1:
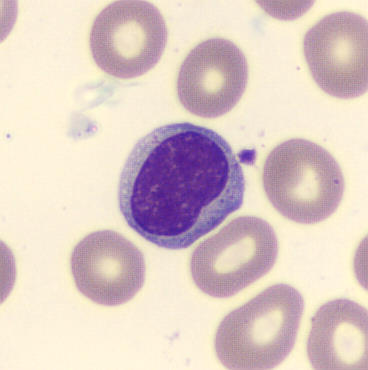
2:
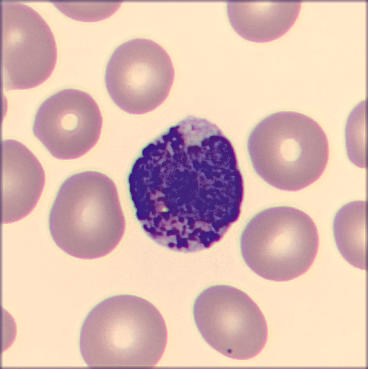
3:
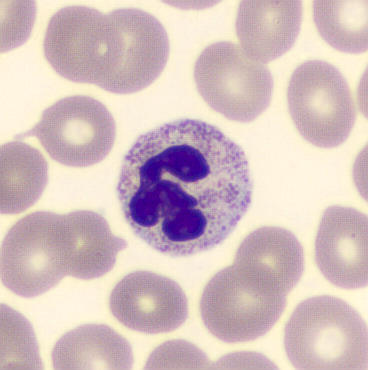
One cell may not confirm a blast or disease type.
Separate pictures from peripheral blood smears.
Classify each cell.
1: lymphocyte
2: basophil
3: neutrophil